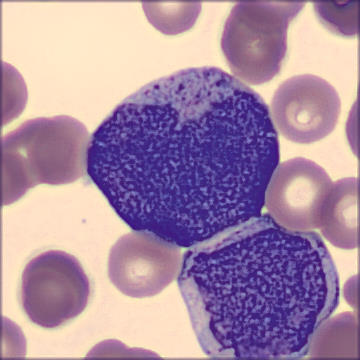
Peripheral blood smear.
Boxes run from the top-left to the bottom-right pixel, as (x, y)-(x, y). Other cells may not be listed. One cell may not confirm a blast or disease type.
Acute promyelocytic leukemia (AML-M3) cell: (84, 64)-(285, 251)
Acute promyelocytic leukemia (AML-M3) cell: (178, 214)-(337, 360)